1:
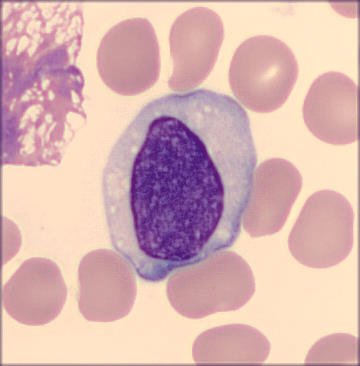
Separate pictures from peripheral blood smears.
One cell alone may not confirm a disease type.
Hyperbasophilic/activated lymphocyte.
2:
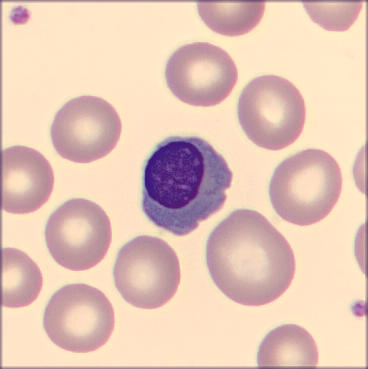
Erythroblast.
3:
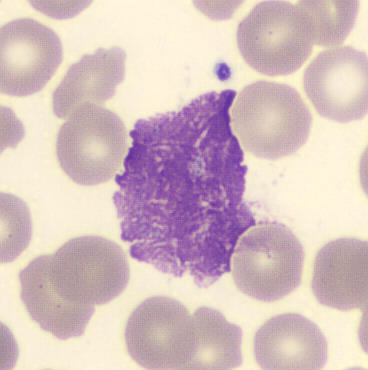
Lysed cell.
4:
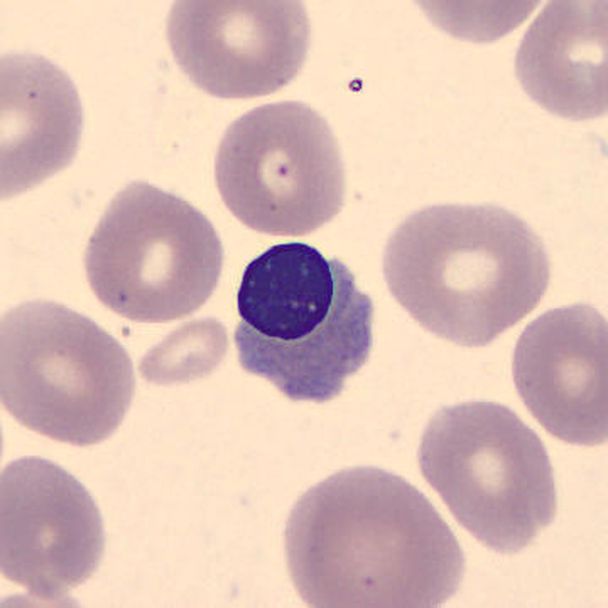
Erythroblast.